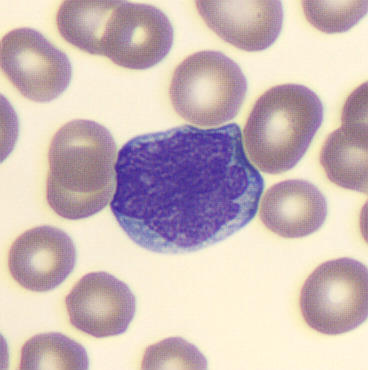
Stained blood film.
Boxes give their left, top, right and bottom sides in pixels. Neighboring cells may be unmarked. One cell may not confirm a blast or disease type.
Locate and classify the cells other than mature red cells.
Undifferentiated blast: left=106, top=125, right=267, bottom=263